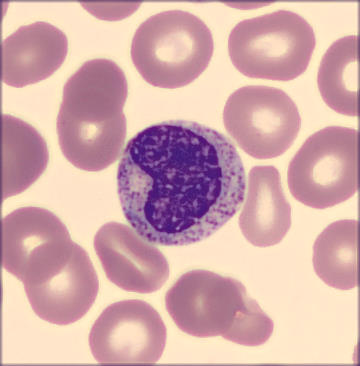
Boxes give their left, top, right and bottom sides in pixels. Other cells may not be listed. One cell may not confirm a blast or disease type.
Stained blood film.
left=116, top=116, right=244, bottom=248: metamyelocyte